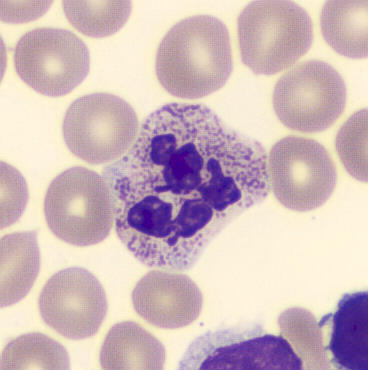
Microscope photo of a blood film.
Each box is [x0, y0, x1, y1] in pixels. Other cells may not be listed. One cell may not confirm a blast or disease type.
[101, 99, 273, 273]: neutrophil